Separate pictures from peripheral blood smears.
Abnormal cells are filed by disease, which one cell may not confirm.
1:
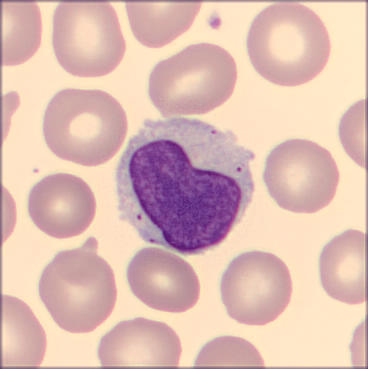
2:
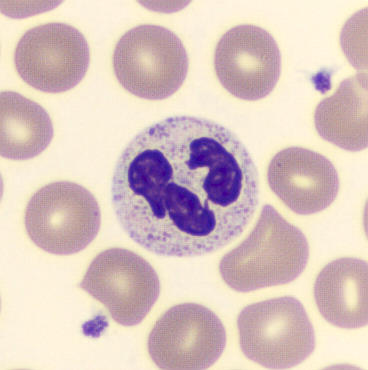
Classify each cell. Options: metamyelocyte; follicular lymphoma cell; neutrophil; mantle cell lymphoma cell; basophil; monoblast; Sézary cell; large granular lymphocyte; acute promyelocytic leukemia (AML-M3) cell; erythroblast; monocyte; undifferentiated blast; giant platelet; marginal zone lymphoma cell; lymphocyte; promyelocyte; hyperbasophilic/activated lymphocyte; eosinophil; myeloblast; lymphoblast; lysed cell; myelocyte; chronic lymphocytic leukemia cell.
1: large granular lymphocyte
2: neutrophil